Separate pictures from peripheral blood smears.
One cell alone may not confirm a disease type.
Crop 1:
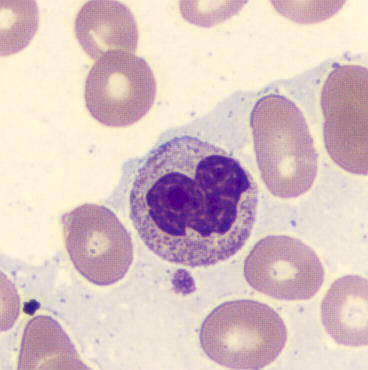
Neutrophil.
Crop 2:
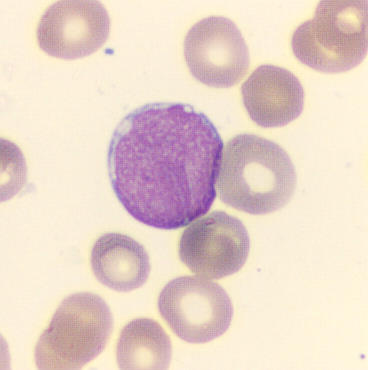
Lymphoblast.